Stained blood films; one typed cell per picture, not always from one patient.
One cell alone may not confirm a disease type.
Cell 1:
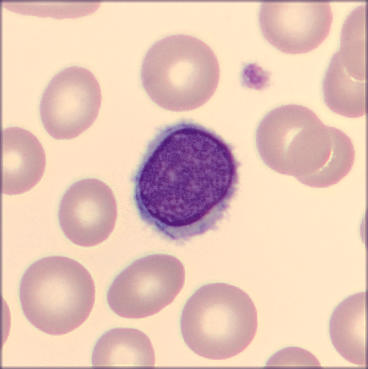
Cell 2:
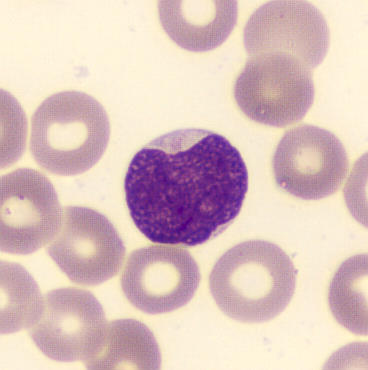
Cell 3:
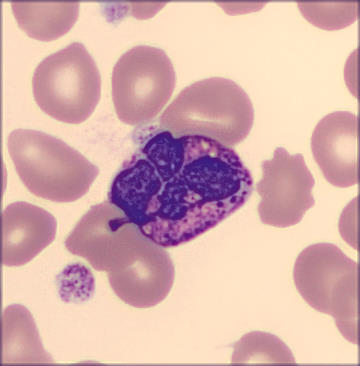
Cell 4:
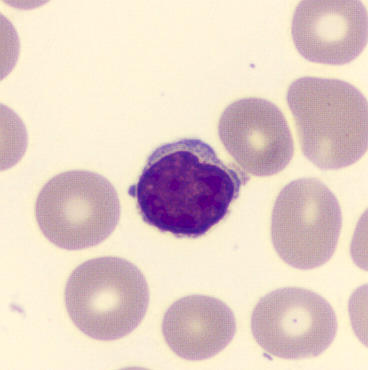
Cell 1: marginal zone lymphoma cell
Cell 2: myeloblast
Cell 3: basophil
Cell 4: Sézary cell